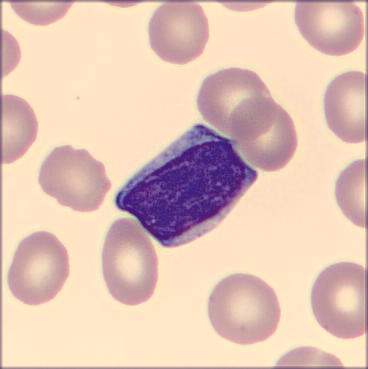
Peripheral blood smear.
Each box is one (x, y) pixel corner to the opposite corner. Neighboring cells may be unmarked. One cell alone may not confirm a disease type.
Chronic lymphocytic leukemia cell: (114, 122) to (257, 249)